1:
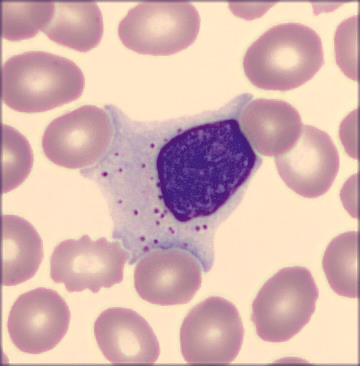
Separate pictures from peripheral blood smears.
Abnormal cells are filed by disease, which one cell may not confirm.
Large granular lymphocyte.
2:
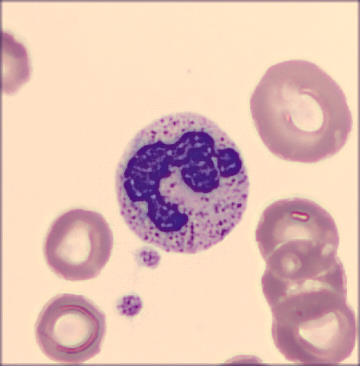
Neutrophil.
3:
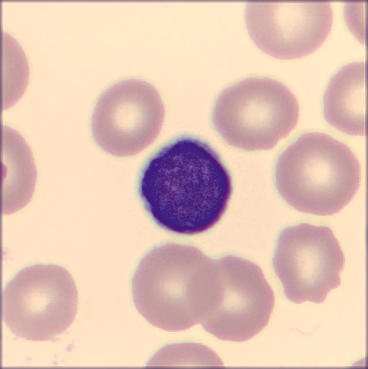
Chronic lymphocytic leukemia cell.
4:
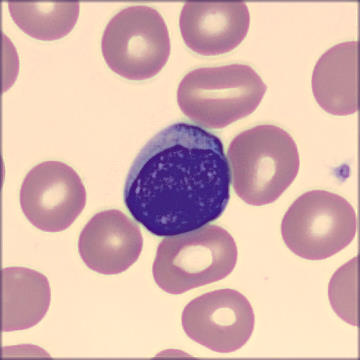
Chronic lymphocytic leukemia cell.
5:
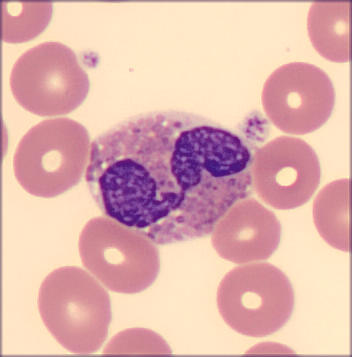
Eosinophil.
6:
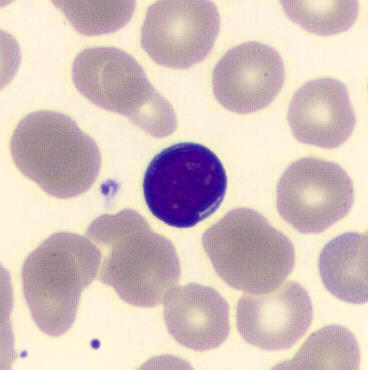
Chronic lymphocytic leukemia cell.